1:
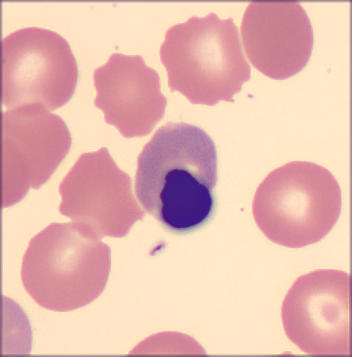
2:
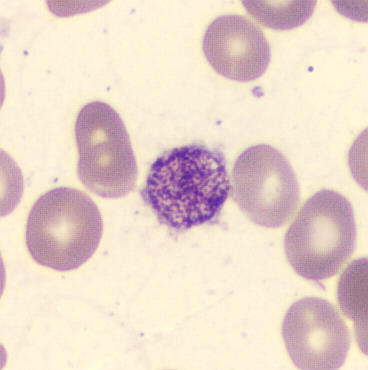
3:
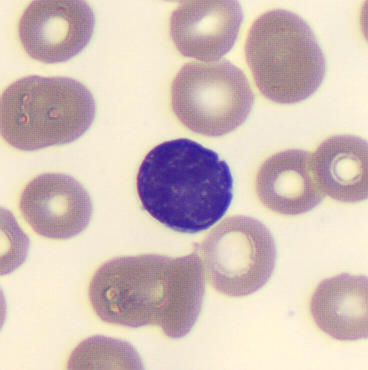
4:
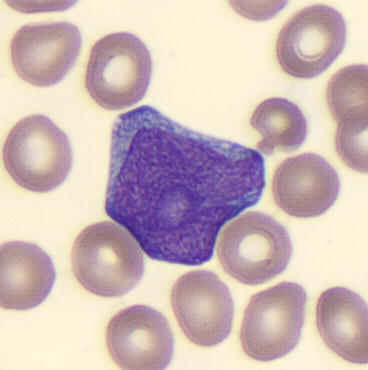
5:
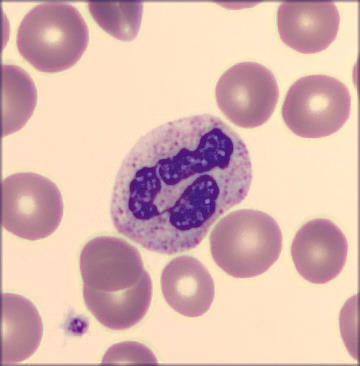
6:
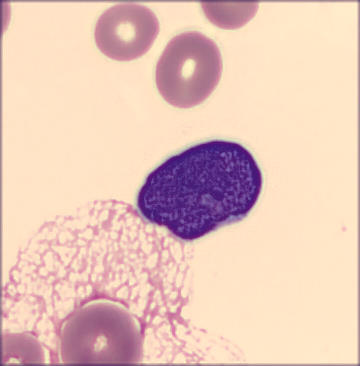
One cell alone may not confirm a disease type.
Stained blood films; one typed cell per picture, not always from one patient.
1: erythroblast
2: giant platelet
3: lymphoblast
4: myeloblast
5: neutrophil
6: lymphoblast